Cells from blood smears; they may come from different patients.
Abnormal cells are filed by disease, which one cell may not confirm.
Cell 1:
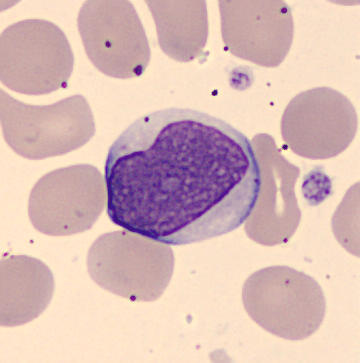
Monocyte.
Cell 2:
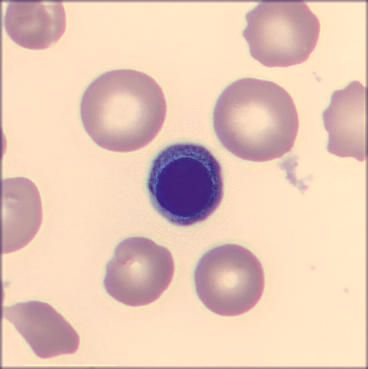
Erythroblast.
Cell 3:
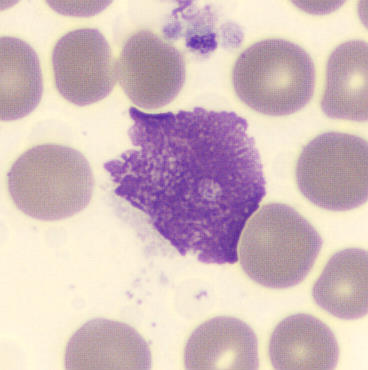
Lysed cell.
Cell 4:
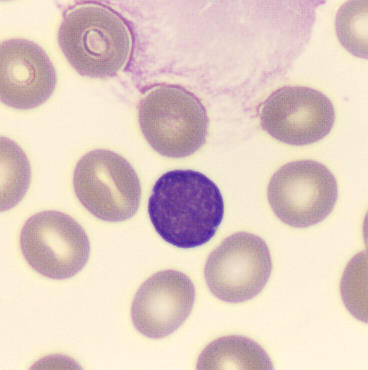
Follicular lymphoma cell.
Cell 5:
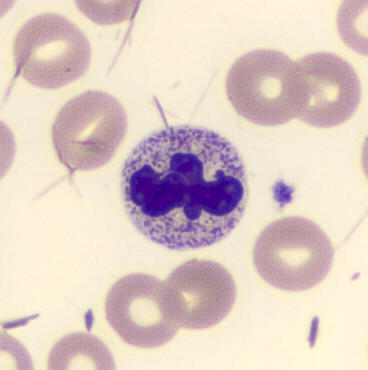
Neutrophil.
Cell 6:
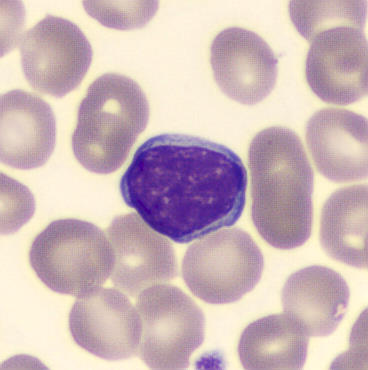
Marginal zone lymphoma cell.